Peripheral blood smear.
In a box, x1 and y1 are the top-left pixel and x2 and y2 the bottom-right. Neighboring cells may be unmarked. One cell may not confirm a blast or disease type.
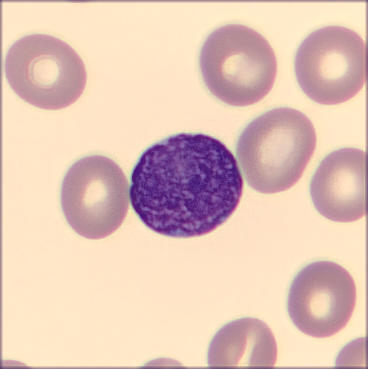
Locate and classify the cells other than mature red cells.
Lymphoblast: x1=128 y1=130 x2=243 y2=240